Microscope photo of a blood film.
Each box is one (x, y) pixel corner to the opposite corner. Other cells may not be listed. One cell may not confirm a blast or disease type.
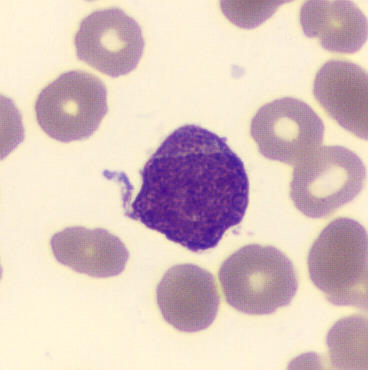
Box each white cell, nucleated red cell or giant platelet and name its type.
Acute promyelocytic leukemia (AML-M3) cell: (122, 121) to (253, 254)